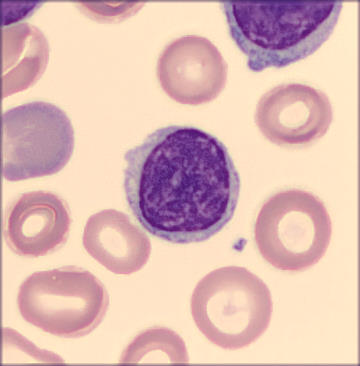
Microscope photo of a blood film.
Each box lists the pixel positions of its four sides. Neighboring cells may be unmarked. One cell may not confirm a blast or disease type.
Chronic lymphocytic leukemia cell: left=0, top=0, right=57, bottom=27
Chronic lymphocytic leukemia cell: left=123, top=123, right=241, bottom=245